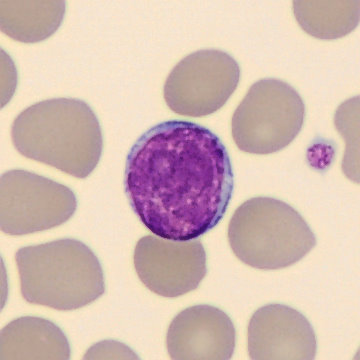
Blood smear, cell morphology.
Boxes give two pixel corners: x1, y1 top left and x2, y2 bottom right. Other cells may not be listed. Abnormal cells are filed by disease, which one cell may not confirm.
x1=121 y1=116 x2=237 y2=245: chronic lymphocytic leukemia cell